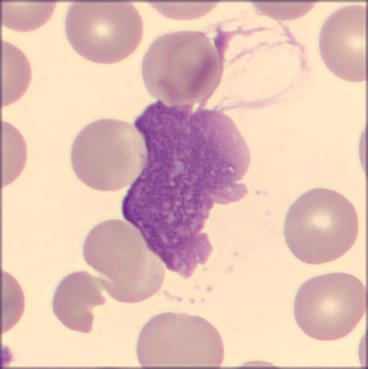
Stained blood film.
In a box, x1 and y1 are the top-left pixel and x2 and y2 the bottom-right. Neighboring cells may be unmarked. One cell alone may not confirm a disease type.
x1=121 y1=101 x2=248 y2=279: lysed cell